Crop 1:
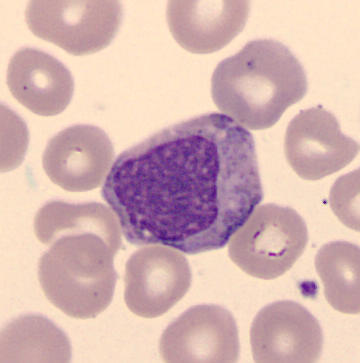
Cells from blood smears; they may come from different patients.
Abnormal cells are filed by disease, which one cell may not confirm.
Myelocyte.
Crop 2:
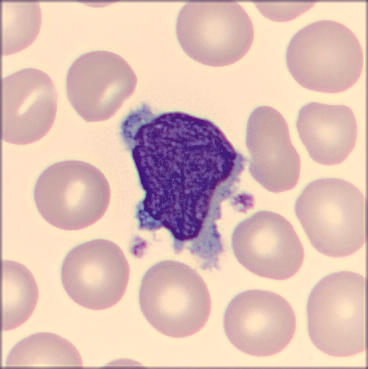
Sézary cell.